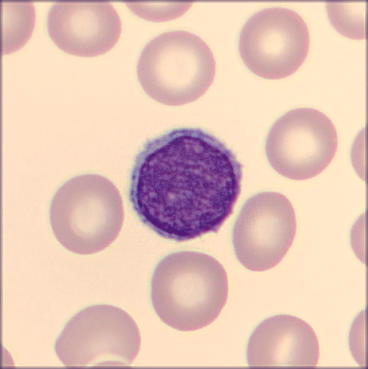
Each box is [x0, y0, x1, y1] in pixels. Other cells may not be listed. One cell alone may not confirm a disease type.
Microscope photo of a blood film.
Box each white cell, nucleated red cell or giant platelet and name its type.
Marginal zone lymphoma cell: [128, 125, 242, 241]